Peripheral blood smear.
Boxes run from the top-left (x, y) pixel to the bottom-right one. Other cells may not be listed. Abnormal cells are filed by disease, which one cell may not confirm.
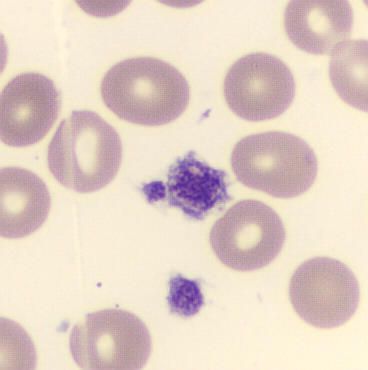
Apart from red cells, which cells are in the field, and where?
Giant platelet: (165, 153) to (230, 222)